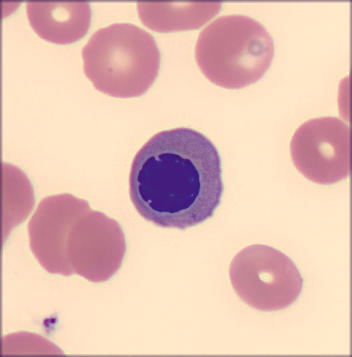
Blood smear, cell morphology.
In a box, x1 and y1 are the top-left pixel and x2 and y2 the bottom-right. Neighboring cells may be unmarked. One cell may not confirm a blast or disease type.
Erythroblast: x1=128 y1=127 x2=224 y2=231